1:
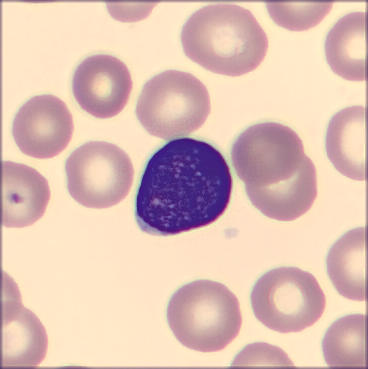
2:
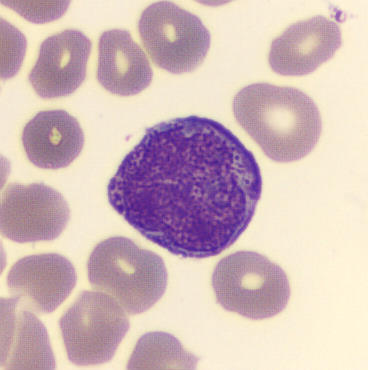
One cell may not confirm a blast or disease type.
Cells from blood smears; they may come from different patients.
1: lymphoblast
2: acute promyelocytic leukemia (AML-M3) cell